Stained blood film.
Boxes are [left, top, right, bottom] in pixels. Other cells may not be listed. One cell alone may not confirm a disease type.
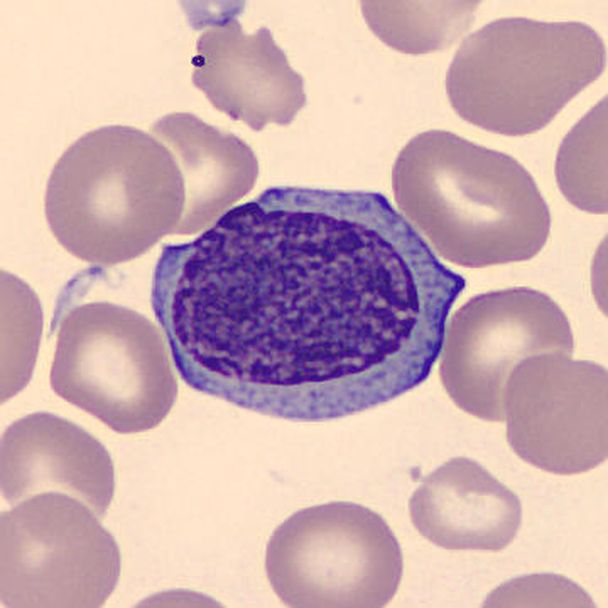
[151, 176, 462, 425]: monoblast